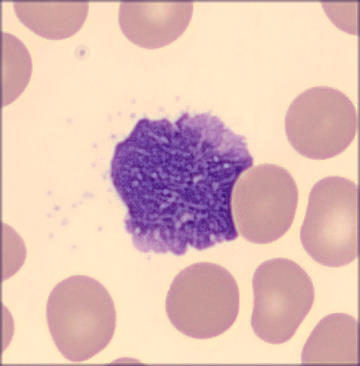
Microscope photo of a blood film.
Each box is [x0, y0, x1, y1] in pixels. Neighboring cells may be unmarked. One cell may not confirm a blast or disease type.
Lysed cell: [108, 107, 252, 256]